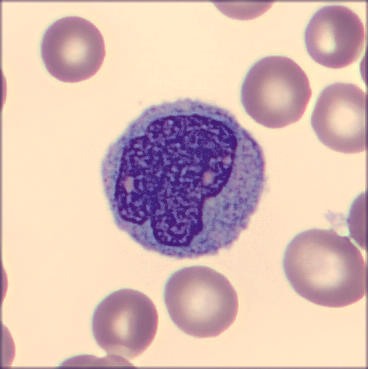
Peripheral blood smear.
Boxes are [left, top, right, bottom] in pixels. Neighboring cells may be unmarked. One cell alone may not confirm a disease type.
[98, 96, 268, 261]: monocyte